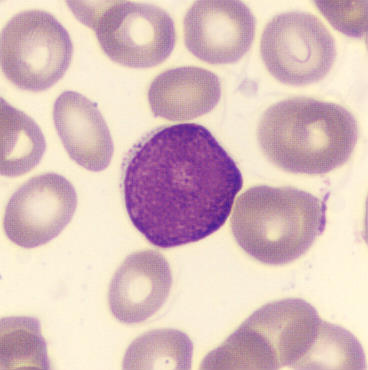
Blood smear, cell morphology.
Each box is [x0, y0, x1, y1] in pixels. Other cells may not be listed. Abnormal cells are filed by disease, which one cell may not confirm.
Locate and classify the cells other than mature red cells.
Lymphoblast: [117, 119, 244, 251]